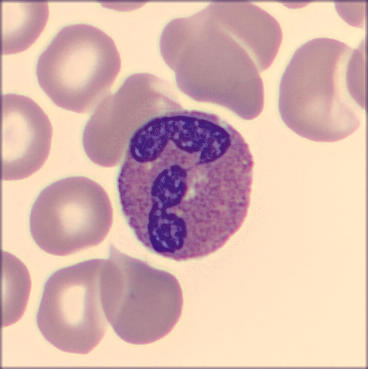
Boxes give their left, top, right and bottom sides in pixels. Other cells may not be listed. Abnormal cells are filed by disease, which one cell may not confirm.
Stained blood film.
left=115, top=105, right=255, bottom=260: eosinophil